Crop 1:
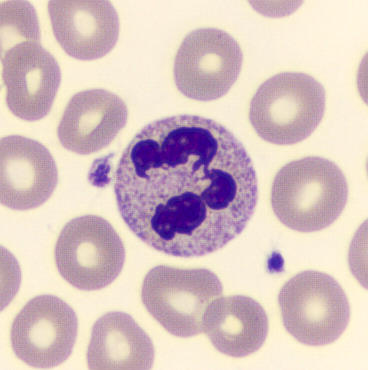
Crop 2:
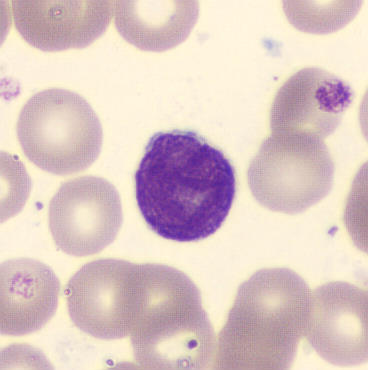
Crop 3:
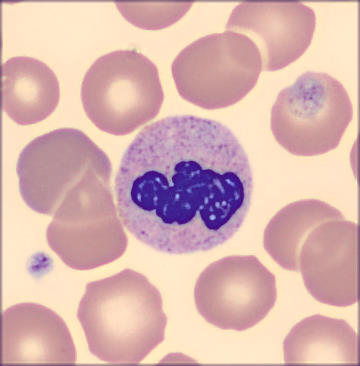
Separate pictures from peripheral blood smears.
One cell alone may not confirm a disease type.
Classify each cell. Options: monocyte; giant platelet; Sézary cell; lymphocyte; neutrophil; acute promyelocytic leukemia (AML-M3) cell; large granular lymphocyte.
Crop 1: neutrophil
Crop 2: Sézary cell
Crop 3: neutrophil